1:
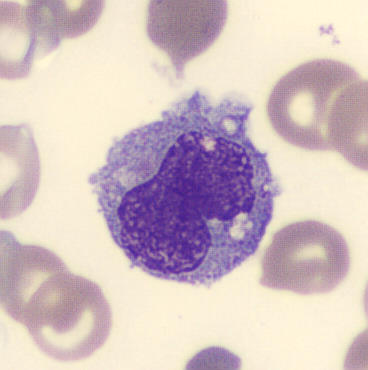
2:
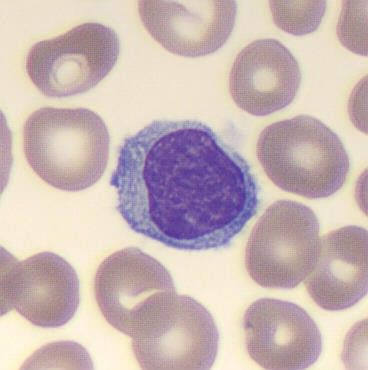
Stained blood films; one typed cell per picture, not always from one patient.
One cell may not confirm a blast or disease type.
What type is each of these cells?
1: monocyte
2: hyperbasophilic/activated lymphocyte